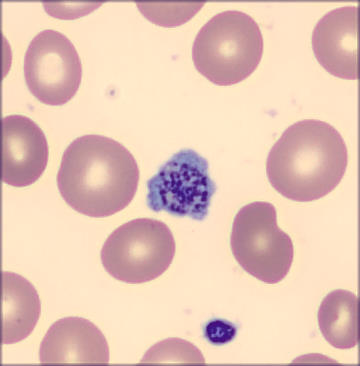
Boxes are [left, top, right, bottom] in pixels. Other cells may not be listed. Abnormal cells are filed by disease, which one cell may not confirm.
Microscope photo of a blood film.
[143, 148, 219, 220]: giant platelet